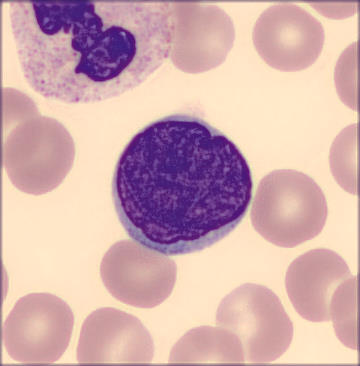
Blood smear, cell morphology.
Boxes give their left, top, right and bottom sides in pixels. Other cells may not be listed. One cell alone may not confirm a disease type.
Sézary cell: left=110, top=113, right=253, bottom=258